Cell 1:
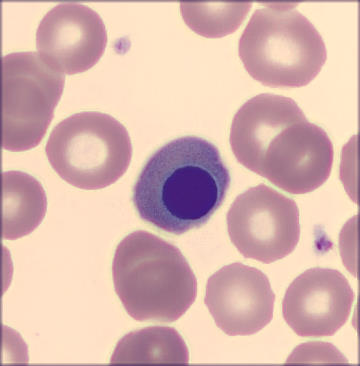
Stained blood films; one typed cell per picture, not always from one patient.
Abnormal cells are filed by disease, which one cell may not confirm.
Erythroblast.
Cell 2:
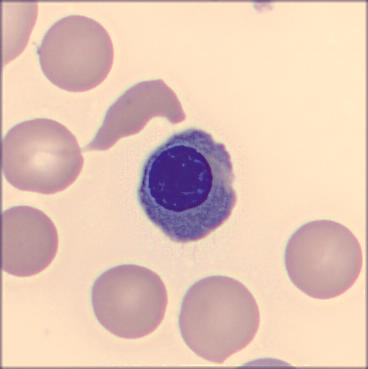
Erythroblast.
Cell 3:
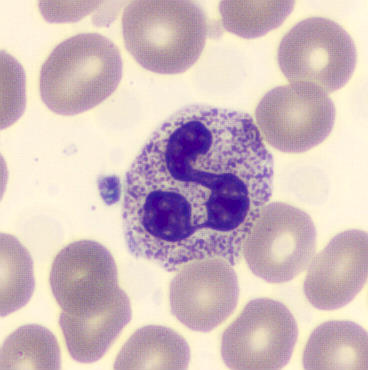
Neutrophil.